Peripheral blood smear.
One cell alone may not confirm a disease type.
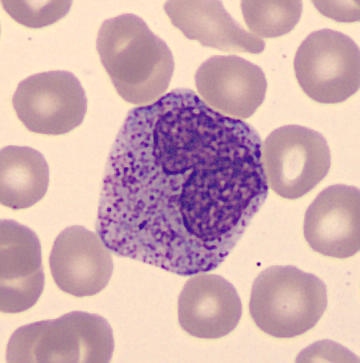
This is a metamyelocyte.